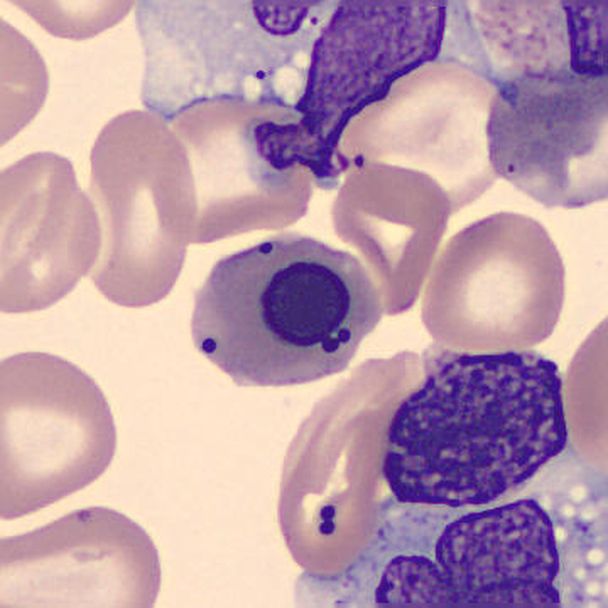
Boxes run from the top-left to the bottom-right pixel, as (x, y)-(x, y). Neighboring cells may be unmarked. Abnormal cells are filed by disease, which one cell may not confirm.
Peripheral blood smear.
(190, 229)-(379, 389): erythroblast